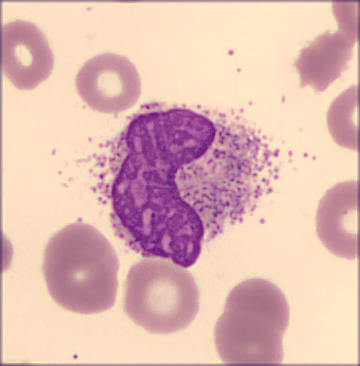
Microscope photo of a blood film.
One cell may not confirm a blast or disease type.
This is a lysed cell.